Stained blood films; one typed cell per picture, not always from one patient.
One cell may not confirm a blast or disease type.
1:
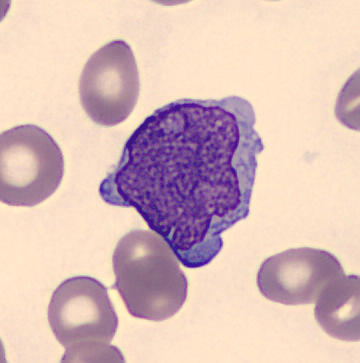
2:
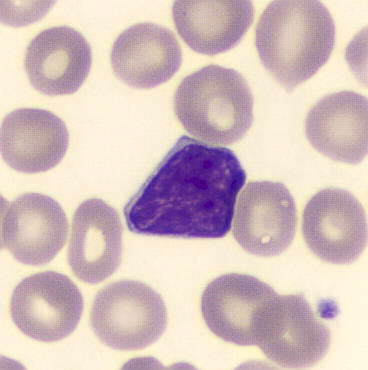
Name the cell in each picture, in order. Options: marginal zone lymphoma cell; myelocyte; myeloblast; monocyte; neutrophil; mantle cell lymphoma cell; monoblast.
1: mantle cell lymphoma cell
2: marginal zone lymphoma cell